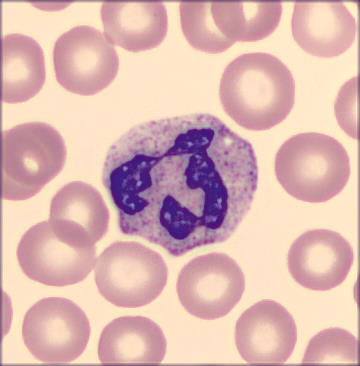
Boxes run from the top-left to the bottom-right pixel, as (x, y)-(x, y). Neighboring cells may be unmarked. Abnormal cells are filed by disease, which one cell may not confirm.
Blood smear, cell morphology.
Neutrophil: (101, 111)-(259, 258)